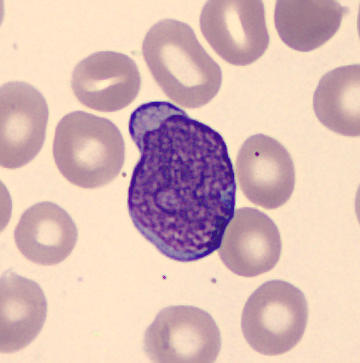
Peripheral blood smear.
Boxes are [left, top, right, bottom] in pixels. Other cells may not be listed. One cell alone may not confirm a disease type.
[124, 99, 236, 261]: lymphoblast